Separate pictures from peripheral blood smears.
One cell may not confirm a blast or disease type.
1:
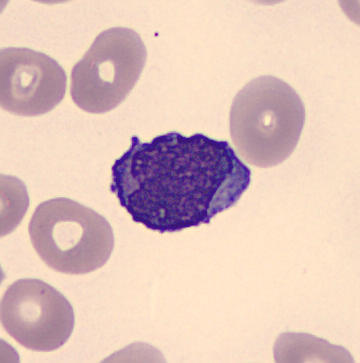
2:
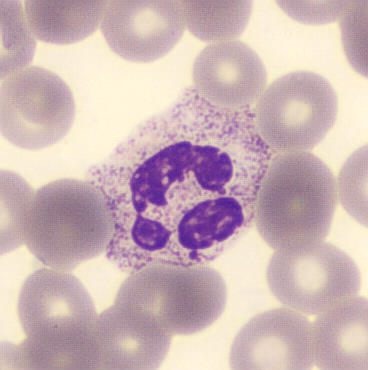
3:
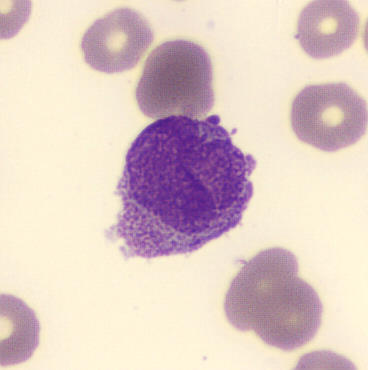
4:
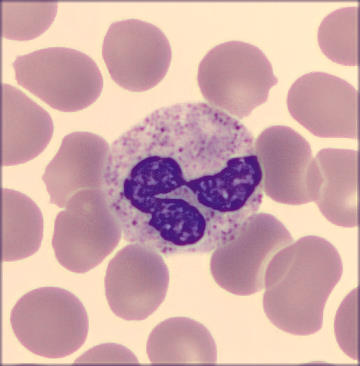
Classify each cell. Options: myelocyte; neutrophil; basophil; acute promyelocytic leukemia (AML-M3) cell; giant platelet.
1: acute promyelocytic leukemia (AML-M3) cell
2: neutrophil
3: acute promyelocytic leukemia (AML-M3) cell
4: neutrophil